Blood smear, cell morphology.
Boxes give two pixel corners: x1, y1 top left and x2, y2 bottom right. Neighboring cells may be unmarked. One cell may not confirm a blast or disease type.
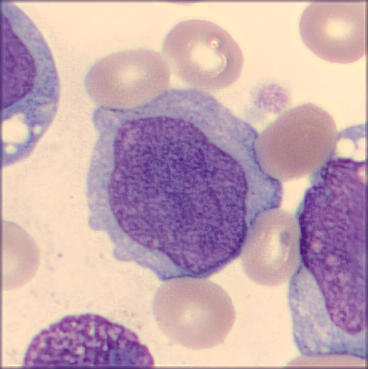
x1=10 y1=296 x2=155 y2=369: lysed cell
x1=83 y1=87 x2=276 y2=282: monoblast
x1=294 y1=114 x2=368 y2=363: monoblast
3 cells are marked: monoblast (2) and lysed cell (1).